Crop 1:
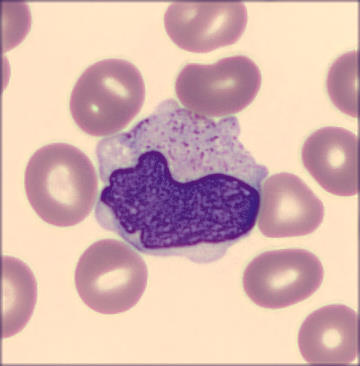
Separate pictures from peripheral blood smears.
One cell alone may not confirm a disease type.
Large granular lymphocyte.
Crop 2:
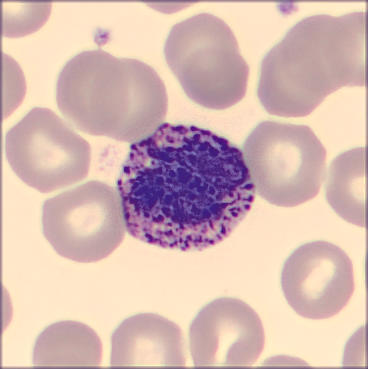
Basophil.